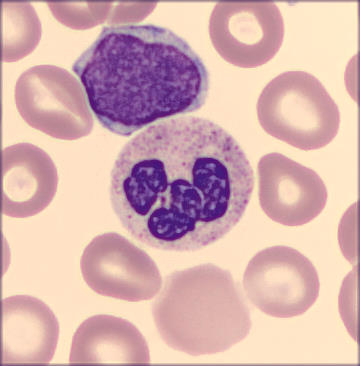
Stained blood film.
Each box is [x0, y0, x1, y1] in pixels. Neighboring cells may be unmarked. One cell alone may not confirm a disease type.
Chronic lymphocytic leukemia cell: [73, 22, 207, 136]
Neutrophil: [100, 121, 256, 244]